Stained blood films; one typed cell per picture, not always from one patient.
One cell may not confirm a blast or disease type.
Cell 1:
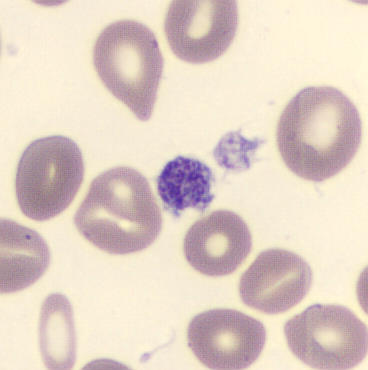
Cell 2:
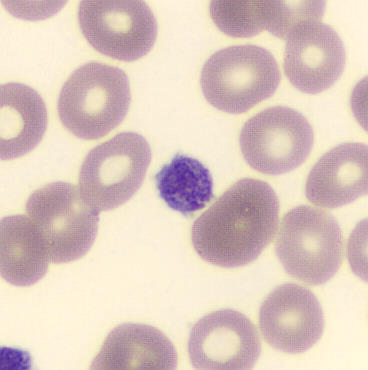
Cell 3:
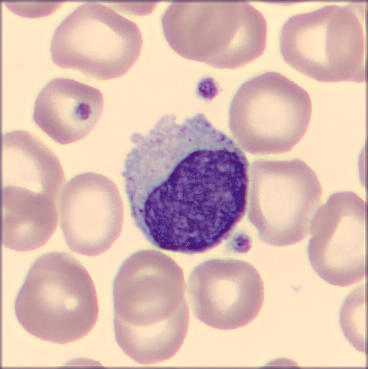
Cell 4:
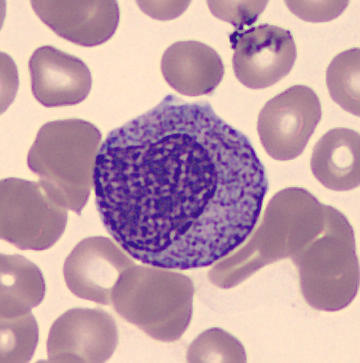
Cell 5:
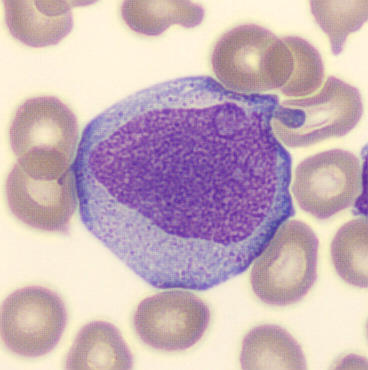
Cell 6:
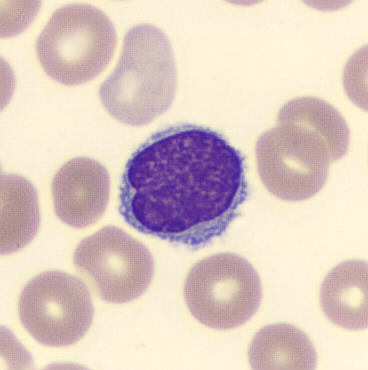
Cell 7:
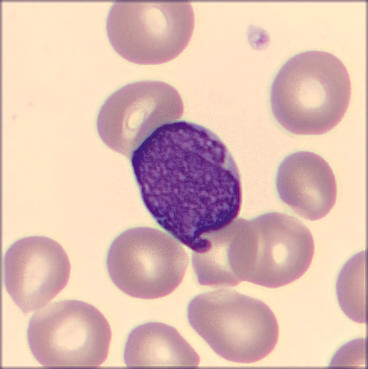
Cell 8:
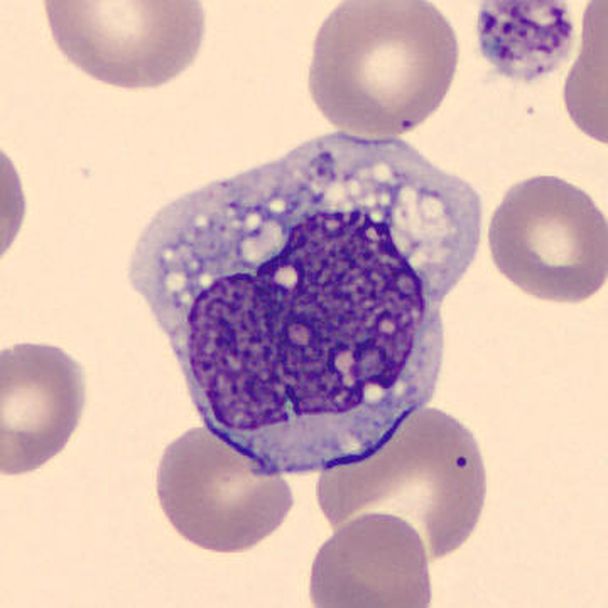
Cell 1: giant platelet
Cell 2: giant platelet
Cell 3: large granular lymphocyte
Cell 4: myelocyte
Cell 5: monoblast
Cell 6: marginal zone lymphoma cell
Cell 7: lymphoblast
Cell 8: monocyte